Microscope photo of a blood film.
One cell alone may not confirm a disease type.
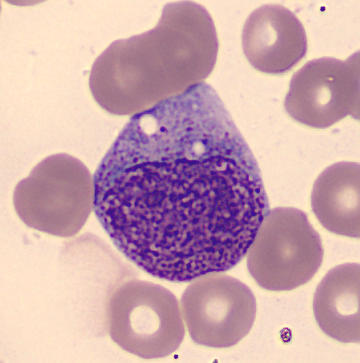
Monocyte.